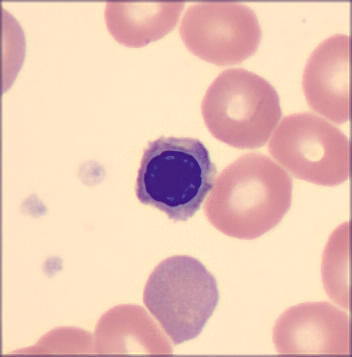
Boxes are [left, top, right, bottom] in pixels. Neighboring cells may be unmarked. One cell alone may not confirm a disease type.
Stained blood film.
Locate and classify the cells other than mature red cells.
Erythroblast: [133, 133, 216, 221]